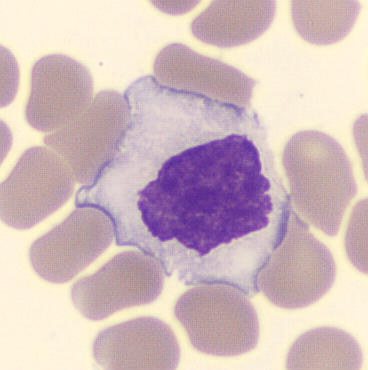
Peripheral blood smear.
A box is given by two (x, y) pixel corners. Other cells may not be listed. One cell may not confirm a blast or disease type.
Hyperbasophilic/activated lymphocyte: (80, 65)-(283, 295)